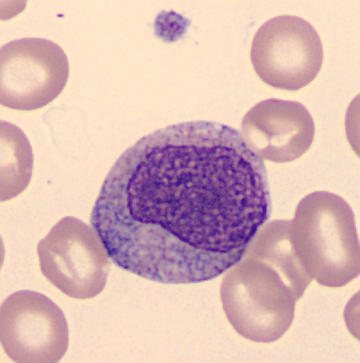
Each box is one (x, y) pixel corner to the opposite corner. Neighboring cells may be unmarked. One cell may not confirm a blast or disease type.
Peripheral blood smear.
(89, 117) to (268, 287): myelocyte